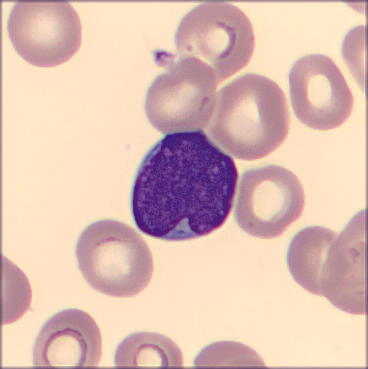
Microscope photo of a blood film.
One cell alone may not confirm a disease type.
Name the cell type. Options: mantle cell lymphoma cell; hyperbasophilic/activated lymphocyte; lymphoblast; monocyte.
The cell is a lymphoblast.